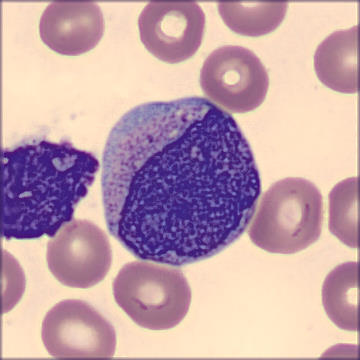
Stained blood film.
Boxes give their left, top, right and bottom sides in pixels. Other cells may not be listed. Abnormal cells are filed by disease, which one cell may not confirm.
Acute promyelocytic leukemia (AML-M3) cell: left=99, top=96, right=263, bottom=268